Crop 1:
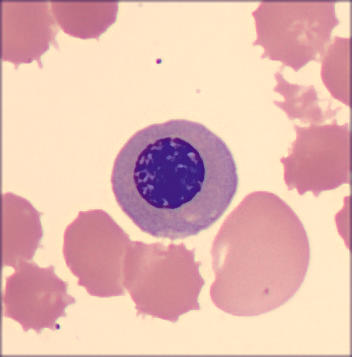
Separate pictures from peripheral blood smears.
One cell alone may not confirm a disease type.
Erythroblast.
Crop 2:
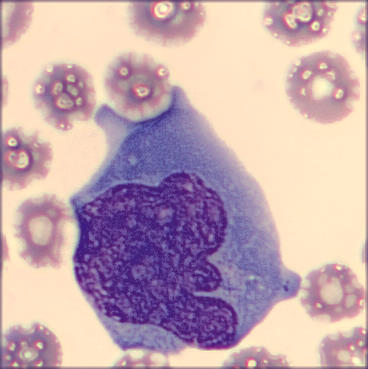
Hyperbasophilic/activated lymphocyte.